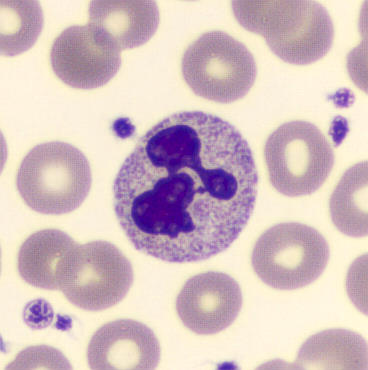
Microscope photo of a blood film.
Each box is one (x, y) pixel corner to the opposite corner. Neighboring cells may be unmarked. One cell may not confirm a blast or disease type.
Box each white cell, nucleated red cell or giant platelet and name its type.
Neutrophil: (111, 108) to (260, 266)